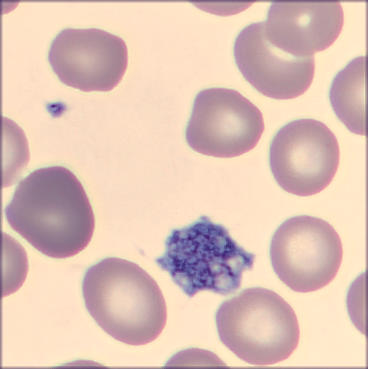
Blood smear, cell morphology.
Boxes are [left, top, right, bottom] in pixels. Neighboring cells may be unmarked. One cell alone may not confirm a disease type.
[157, 214, 251, 295]: giant platelet